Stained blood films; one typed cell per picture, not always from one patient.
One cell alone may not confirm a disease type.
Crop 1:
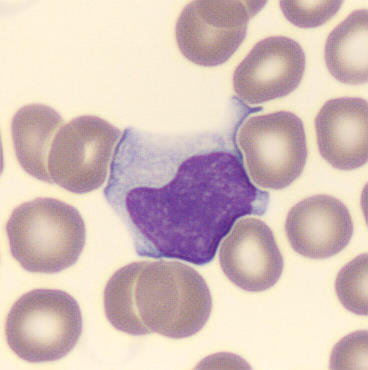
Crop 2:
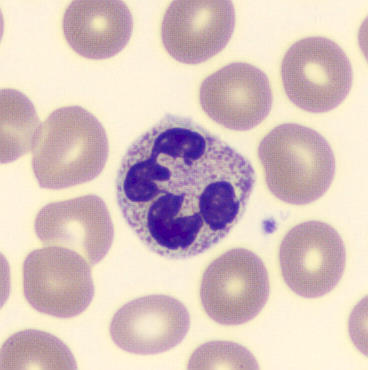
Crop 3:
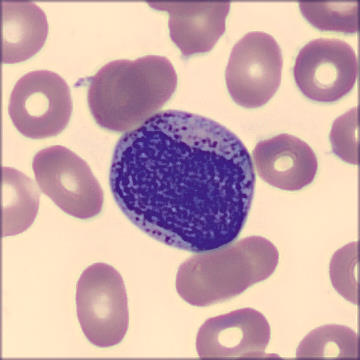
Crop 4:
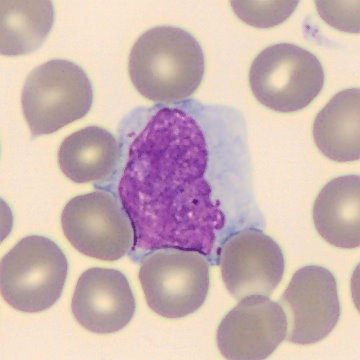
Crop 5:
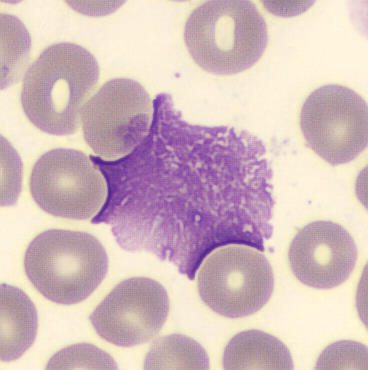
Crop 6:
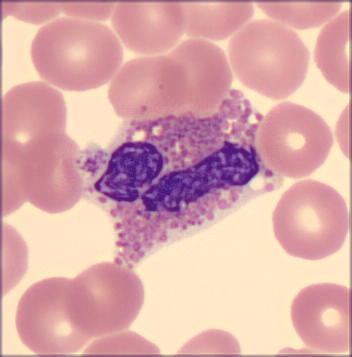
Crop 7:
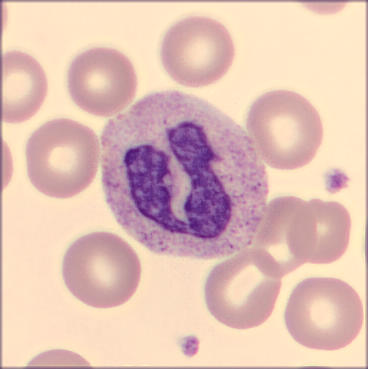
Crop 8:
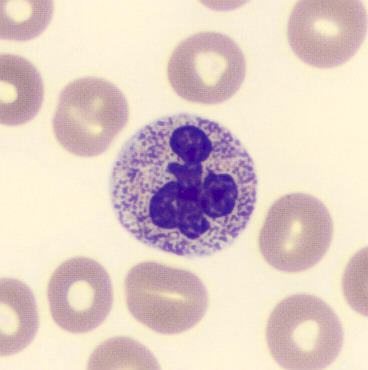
Crop 1: hyperbasophilic/activated lymphocyte
Crop 2: neutrophil
Crop 3: acute promyelocytic leukemia (AML-M3) cell
Crop 4: hyperbasophilic/activated lymphocyte
Crop 5: lysed cell
Crop 6: eosinophil
Crop 7: neutrophil
Crop 8: neutrophil